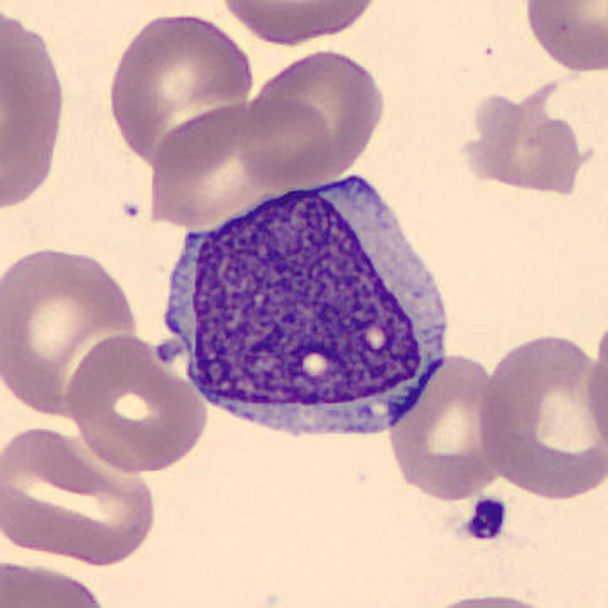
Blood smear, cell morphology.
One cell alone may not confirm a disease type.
The cell is a myeloblast.